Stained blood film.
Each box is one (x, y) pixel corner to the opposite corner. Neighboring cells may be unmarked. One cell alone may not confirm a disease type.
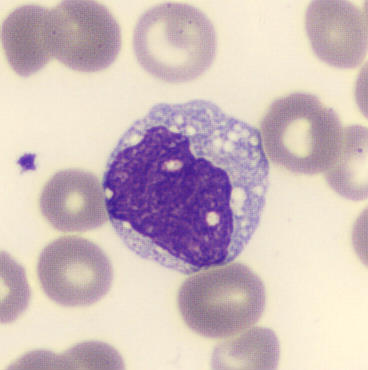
(97, 97) to (273, 277): monocyte